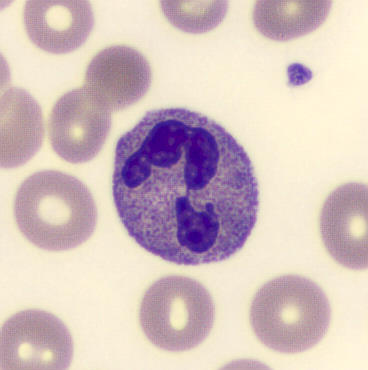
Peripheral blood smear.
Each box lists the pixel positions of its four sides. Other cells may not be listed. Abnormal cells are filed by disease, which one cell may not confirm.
Neutrophil: left=109, top=105, right=261, bottom=267